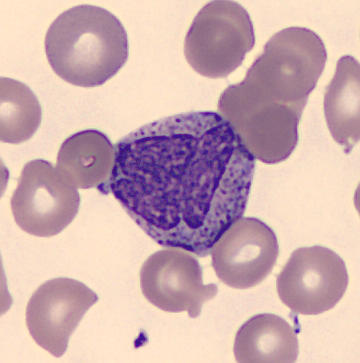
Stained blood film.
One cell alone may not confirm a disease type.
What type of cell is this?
The cell is a myelocyte.